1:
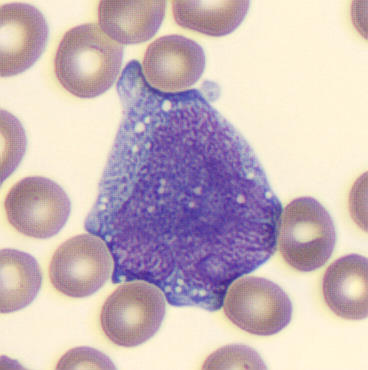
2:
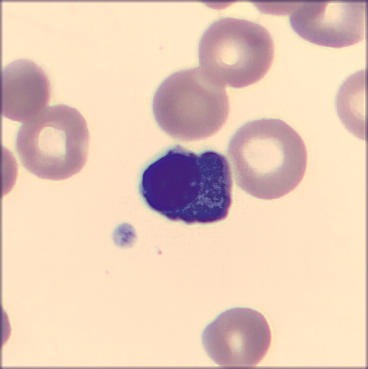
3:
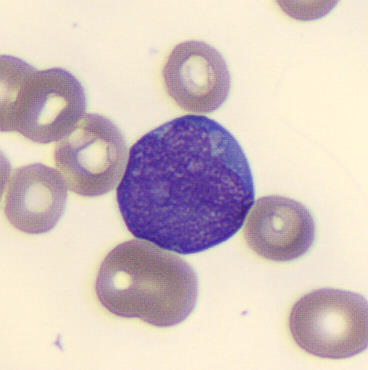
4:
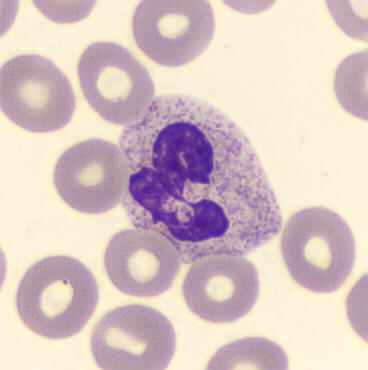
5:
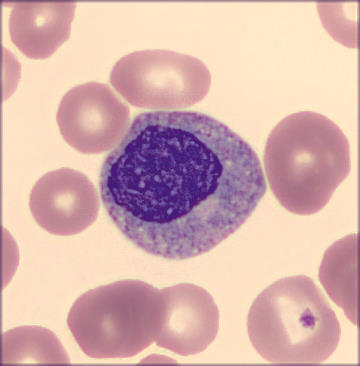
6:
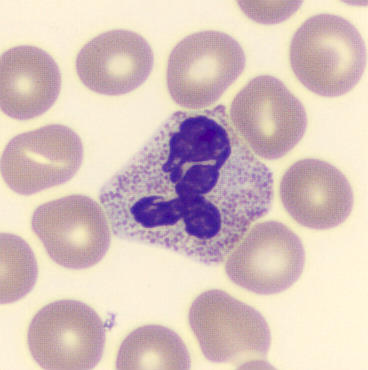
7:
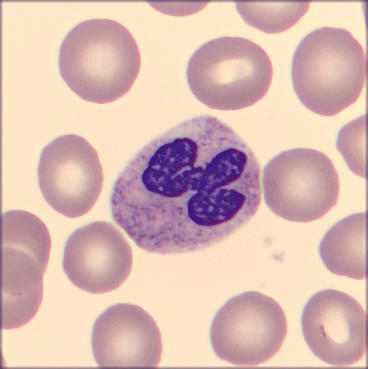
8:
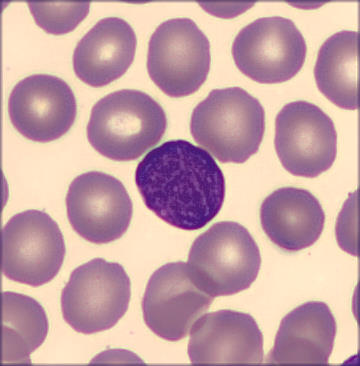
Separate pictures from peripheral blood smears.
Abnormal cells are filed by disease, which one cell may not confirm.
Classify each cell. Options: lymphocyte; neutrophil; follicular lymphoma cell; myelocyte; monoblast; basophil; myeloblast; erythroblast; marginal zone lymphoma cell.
1: monoblast
2: erythroblast
3: myeloblast
4: neutrophil
5: myelocyte
6: neutrophil
7: neutrophil
8: follicular lymphoma cell